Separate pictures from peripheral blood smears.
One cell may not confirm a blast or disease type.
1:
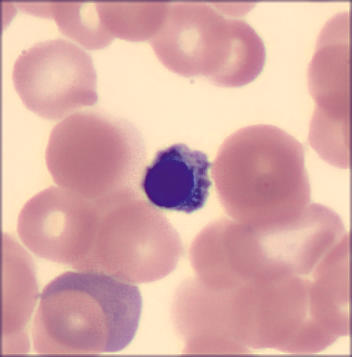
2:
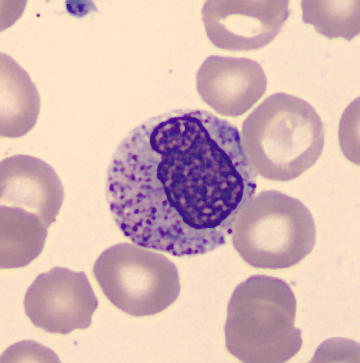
1: erythroblast
2: metamyelocyte